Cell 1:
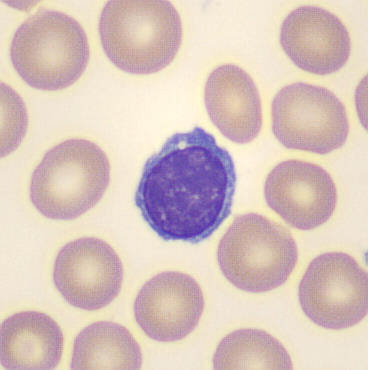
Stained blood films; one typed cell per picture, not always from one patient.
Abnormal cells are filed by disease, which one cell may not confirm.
Chronic lymphocytic leukemia cell.
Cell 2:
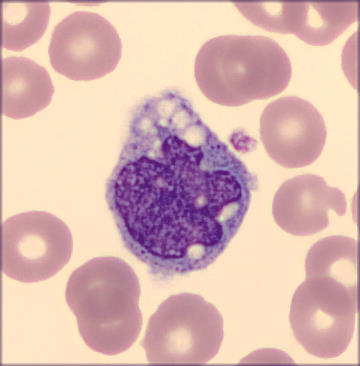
Monocyte.
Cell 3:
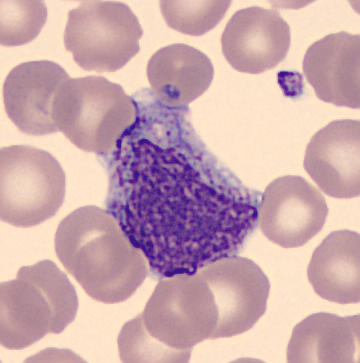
Myelocyte.
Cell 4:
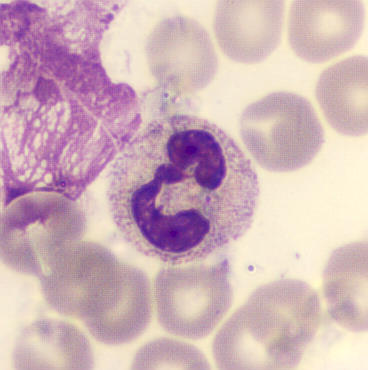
Neutrophil.
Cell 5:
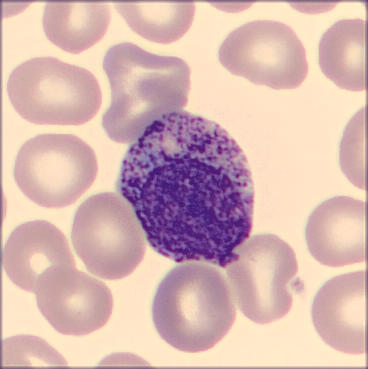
Myelocyte.
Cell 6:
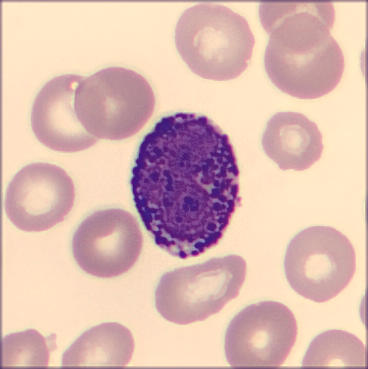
Basophil.